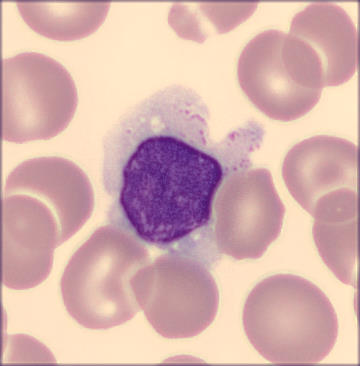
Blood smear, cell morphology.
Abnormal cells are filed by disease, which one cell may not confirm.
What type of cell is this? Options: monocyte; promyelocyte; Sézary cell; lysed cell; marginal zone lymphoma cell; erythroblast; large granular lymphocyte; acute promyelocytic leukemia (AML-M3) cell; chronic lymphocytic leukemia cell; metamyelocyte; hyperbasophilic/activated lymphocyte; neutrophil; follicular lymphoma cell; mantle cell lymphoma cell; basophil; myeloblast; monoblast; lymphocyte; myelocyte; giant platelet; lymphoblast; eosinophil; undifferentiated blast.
The cell is a large granular lymphocyte.